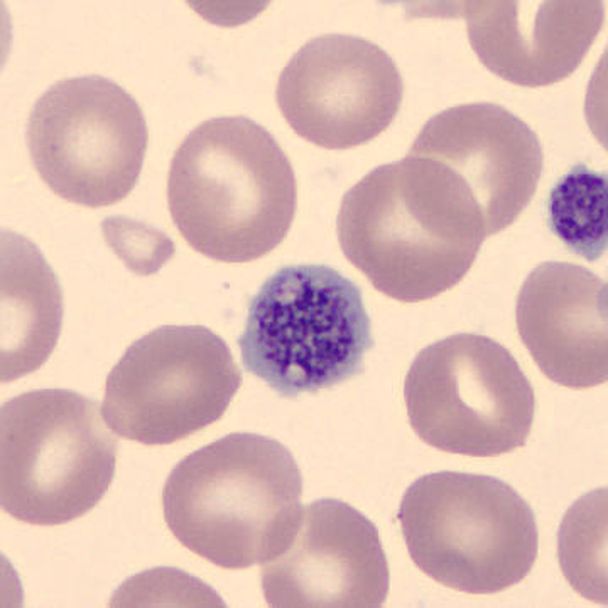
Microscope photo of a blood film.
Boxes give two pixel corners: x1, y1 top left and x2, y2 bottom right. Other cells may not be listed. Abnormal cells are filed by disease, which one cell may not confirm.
x1=239 y1=265 x2=373 y2=393: giant platelet